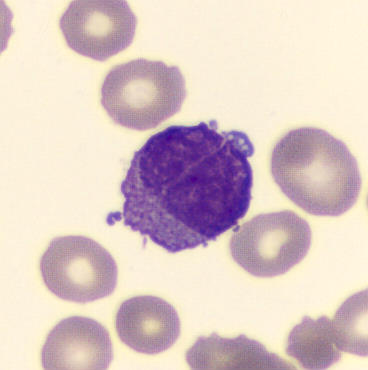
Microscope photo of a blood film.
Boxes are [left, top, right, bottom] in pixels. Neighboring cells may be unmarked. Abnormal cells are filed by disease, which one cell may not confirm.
[118, 119, 257, 255]: acute promyelocytic leukemia (AML-M3) cell